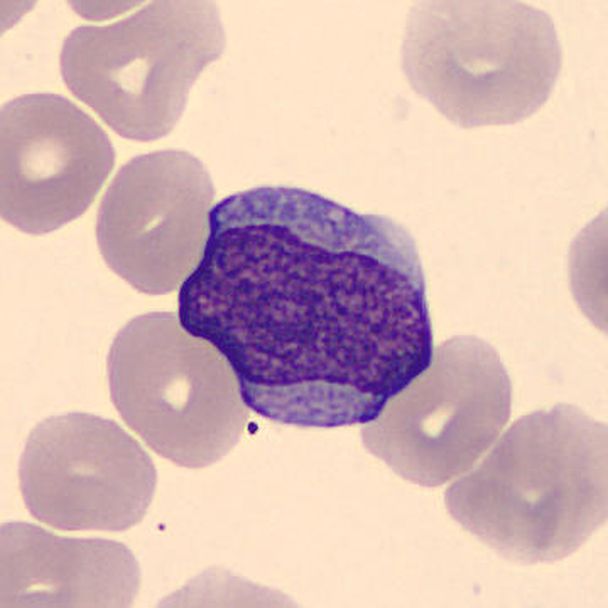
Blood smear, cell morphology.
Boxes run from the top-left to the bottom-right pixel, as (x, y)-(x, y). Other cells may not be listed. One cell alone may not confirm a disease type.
Myeloblast: (177, 182)-(436, 430)